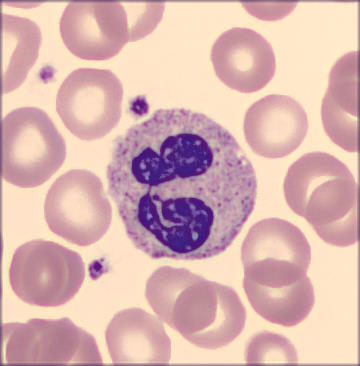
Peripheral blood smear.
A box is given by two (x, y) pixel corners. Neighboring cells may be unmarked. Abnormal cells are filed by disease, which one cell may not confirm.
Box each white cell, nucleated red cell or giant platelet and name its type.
Neutrophil: (105, 107)-(257, 262)